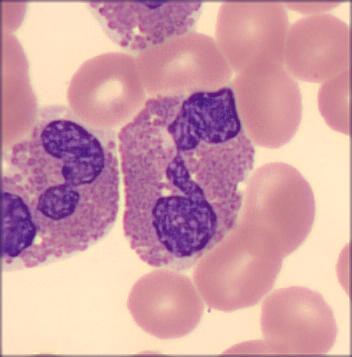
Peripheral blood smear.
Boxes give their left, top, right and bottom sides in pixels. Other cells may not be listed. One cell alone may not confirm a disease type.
3 cells are marked: eosinophil (2) and lysed cell (1).
left=1, top=101, right=121, bottom=274: eosinophil
left=79, top=0, right=208, bottom=50: lysed cell
left=118, top=85, right=254, bottom=274: eosinophil